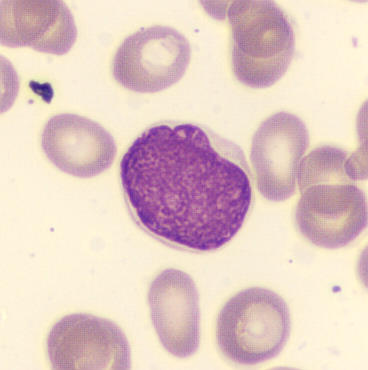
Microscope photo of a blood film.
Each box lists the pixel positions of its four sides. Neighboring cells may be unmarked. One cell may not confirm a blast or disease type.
Lymphoblast: left=117, top=117, right=256, bottom=257